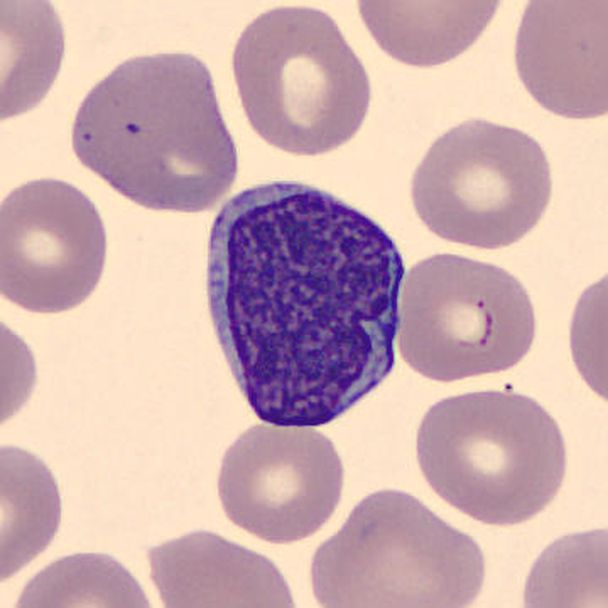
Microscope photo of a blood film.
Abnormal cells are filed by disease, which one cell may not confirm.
Lymphocyte.